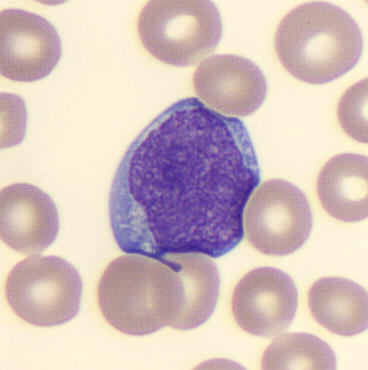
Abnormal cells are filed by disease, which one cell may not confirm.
Peripheral blood smear.
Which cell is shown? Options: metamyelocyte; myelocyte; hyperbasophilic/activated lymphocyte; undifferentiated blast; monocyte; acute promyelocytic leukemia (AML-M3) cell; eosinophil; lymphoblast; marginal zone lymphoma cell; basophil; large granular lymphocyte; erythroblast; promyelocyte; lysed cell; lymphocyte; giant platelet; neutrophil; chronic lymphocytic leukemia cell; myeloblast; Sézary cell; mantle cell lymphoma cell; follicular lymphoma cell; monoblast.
The cell is an undifferentiated blast.